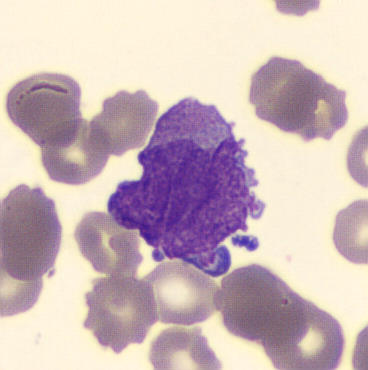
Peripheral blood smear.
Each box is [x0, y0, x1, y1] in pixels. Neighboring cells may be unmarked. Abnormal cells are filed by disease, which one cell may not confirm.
Acute promyelocytic leukemia (AML-M3) cell: [110, 97, 263, 277]